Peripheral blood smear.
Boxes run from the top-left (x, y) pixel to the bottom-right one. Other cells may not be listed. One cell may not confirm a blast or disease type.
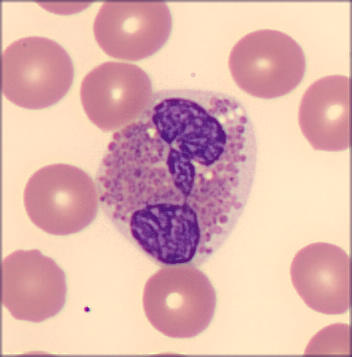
Eosinophil: (96, 86) to (258, 271)